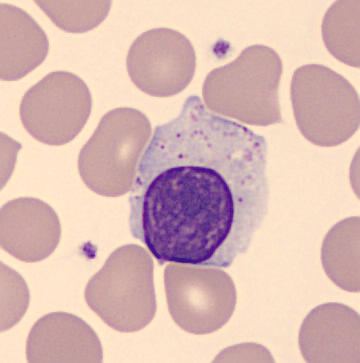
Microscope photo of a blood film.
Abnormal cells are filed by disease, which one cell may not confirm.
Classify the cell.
Large granular lymphocyte.